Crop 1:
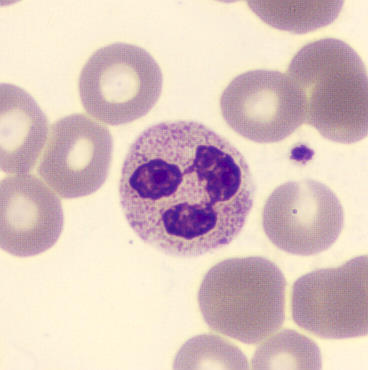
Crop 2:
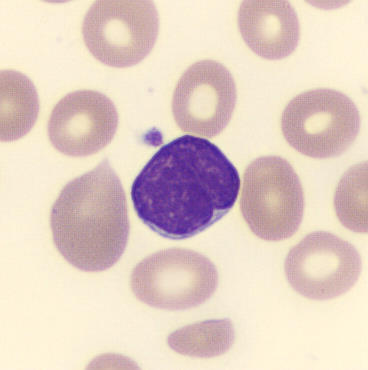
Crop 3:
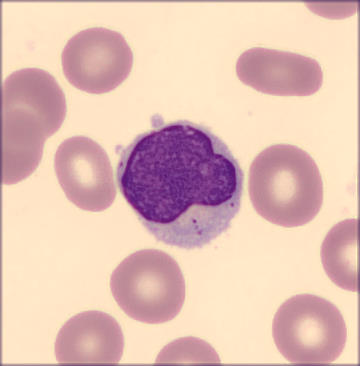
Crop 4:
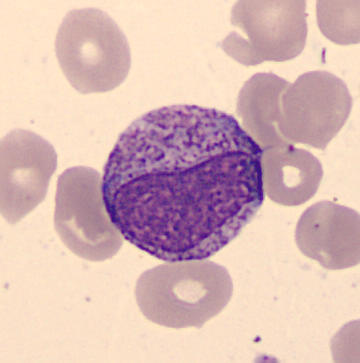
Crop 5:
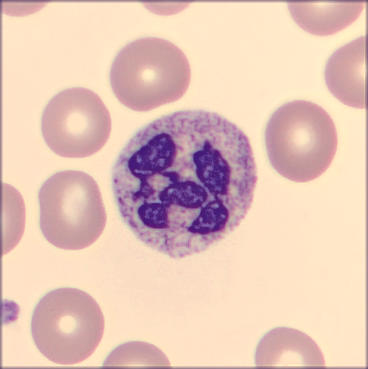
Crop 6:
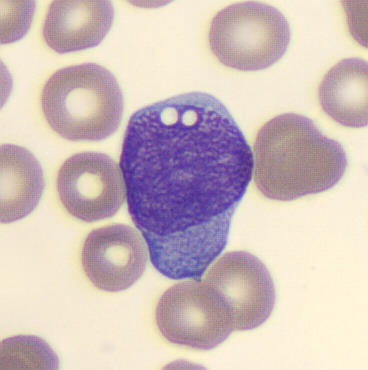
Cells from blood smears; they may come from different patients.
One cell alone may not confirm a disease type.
Crop 1: neutrophil
Crop 2: mantle cell lymphoma cell
Crop 3: large granular lymphocyte
Crop 4: myelocyte
Crop 5: neutrophil
Crop 6: myeloblast